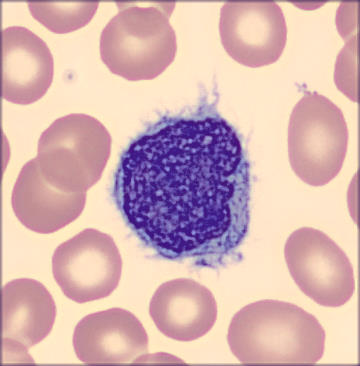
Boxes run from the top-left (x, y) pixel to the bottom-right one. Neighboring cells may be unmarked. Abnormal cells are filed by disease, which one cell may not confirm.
Peripheral blood smear.
(110, 104) to (254, 271): marginal zone lymphoma cell